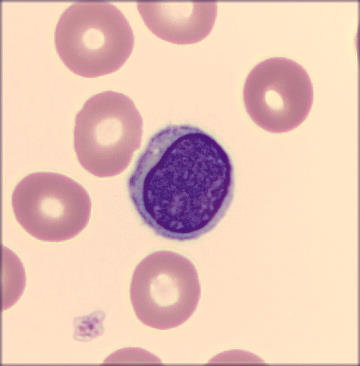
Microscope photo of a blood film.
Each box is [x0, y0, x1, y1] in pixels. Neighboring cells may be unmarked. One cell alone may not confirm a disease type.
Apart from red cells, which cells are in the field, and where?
Lymphocyte: [128, 122, 235, 240]